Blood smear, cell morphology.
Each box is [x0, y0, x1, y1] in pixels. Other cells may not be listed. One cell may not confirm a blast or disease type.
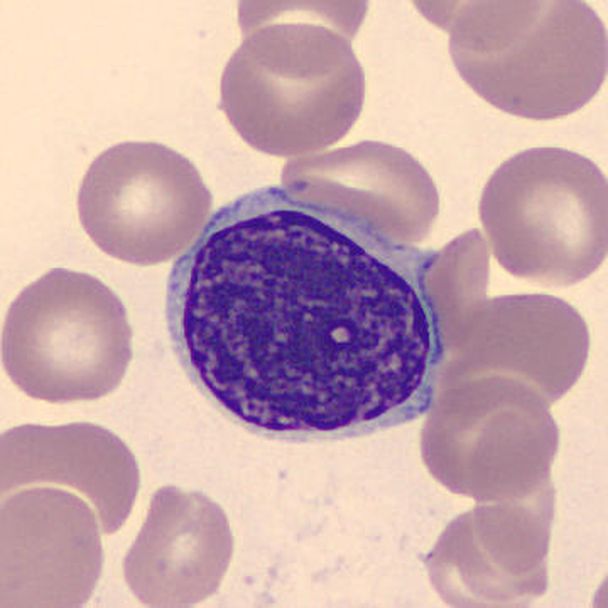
[163, 180, 438, 443]: chronic lymphocytic leukemia cell